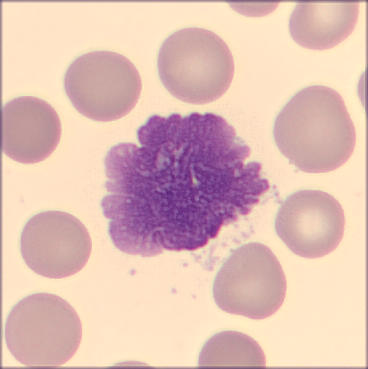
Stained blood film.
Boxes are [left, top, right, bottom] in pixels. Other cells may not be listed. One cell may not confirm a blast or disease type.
Lysed cell: [98, 109, 268, 269]